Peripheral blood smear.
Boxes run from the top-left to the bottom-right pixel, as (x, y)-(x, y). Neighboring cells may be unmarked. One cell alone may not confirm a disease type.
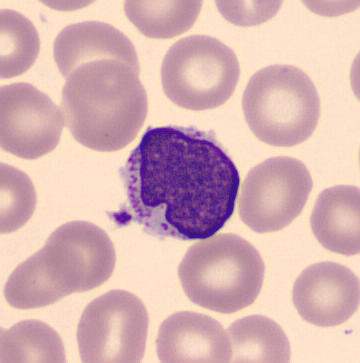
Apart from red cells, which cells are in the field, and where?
Large granular lymphocyte: (120, 123)-(240, 241)